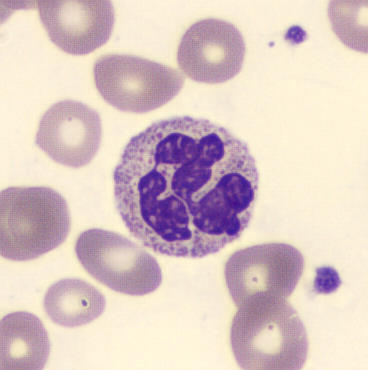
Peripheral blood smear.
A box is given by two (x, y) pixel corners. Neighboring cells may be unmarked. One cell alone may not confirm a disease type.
Neutrophil: (110, 113)-(261, 262)